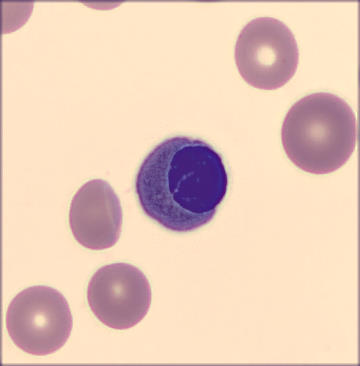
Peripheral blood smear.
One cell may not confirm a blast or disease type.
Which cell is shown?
The cell is an erythroblast.